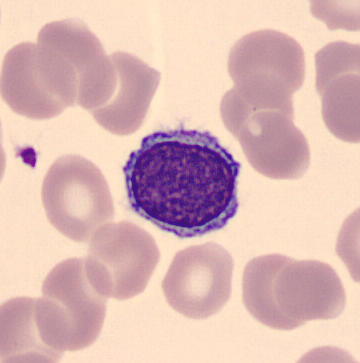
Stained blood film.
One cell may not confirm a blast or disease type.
Cell type: marginal zone lymphoma cell.